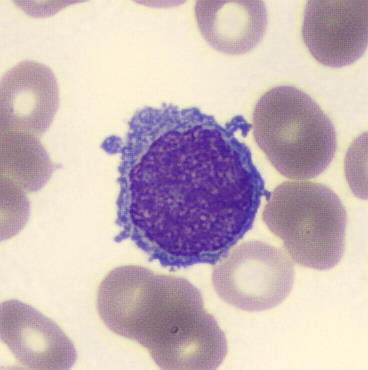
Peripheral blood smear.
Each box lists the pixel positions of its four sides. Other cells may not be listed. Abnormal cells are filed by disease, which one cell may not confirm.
Undifferentiated blast: left=112, top=102, right=266, bottom=271